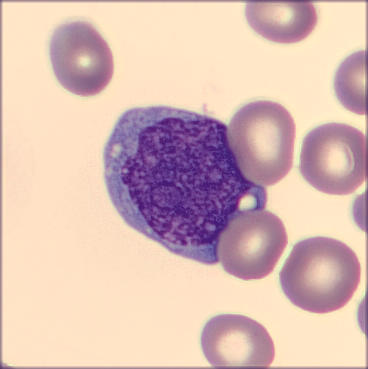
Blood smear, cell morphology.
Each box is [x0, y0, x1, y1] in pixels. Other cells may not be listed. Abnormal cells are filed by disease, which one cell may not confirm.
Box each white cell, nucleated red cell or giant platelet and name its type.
Lymphoblast: [101, 104, 247, 265]